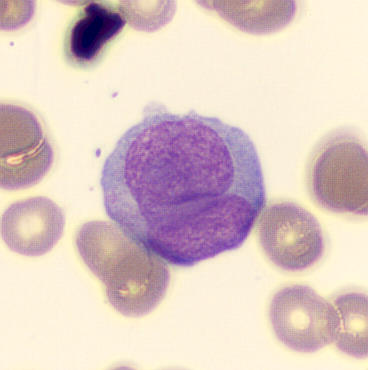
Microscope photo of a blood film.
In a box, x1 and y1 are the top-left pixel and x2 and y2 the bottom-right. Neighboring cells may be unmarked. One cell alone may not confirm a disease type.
x1=98 y1=105 x2=270 y2=268: acute promyelocytic leukemia (AML-M3) cell